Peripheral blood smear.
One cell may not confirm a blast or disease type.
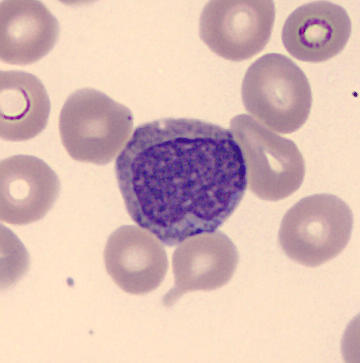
The cell is a myelocyte.